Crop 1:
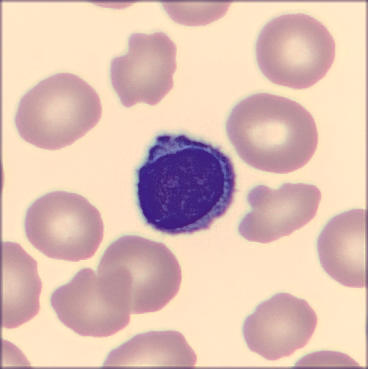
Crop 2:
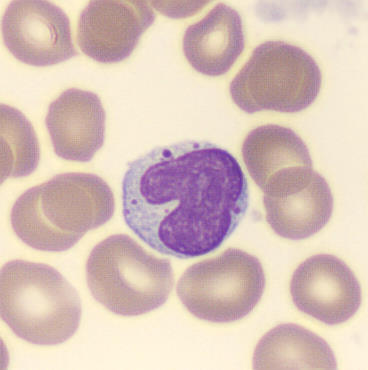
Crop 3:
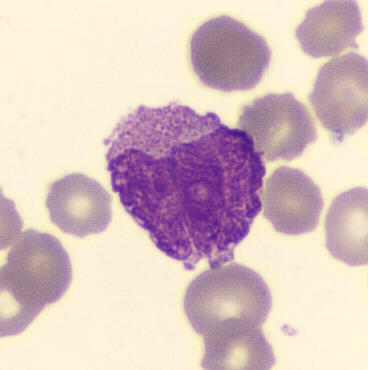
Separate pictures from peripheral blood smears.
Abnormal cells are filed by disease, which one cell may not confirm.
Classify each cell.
Crop 1: lymphocyte
Crop 2: large granular lymphocyte
Crop 3: acute promyelocytic leukemia (AML-M3) cell